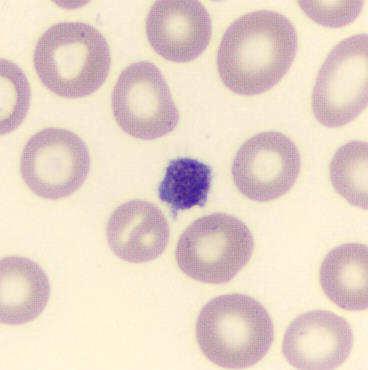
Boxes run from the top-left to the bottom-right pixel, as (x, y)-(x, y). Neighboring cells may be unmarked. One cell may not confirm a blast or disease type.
Peripheral blood smear.
(144, 152)-(209, 219): giant platelet